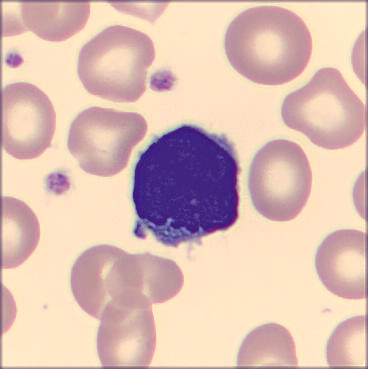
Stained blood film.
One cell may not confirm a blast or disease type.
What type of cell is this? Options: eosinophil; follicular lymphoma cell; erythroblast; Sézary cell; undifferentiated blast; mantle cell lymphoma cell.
Sézary cell.